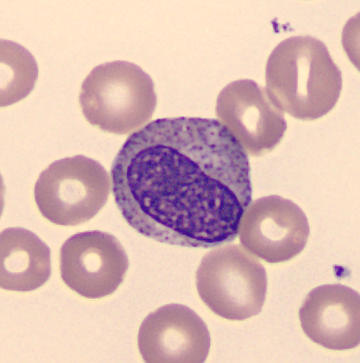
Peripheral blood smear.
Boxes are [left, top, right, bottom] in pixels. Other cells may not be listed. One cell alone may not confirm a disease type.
[109, 113, 253, 251]: myelocyte